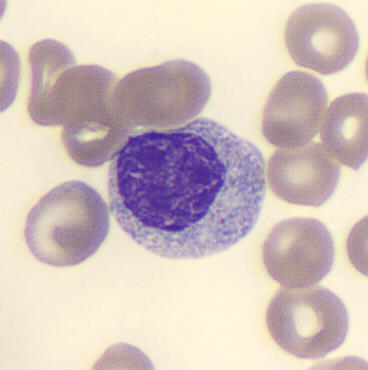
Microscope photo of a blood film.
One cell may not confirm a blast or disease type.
Classified as a myelocyte.